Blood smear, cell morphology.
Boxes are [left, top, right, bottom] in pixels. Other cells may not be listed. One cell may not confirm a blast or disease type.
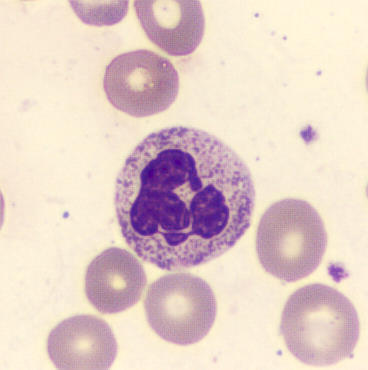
[110, 123, 256, 272]: neutrophil